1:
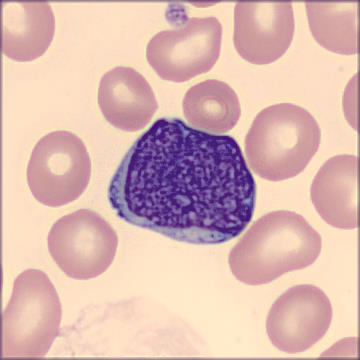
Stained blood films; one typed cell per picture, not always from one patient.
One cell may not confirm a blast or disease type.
Undifferentiated blast.
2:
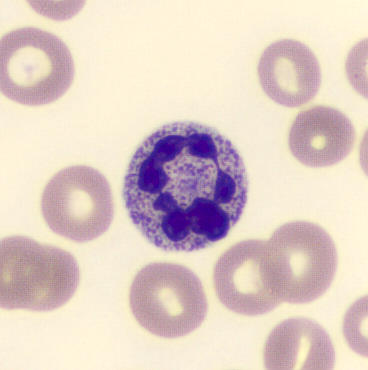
Neutrophil.
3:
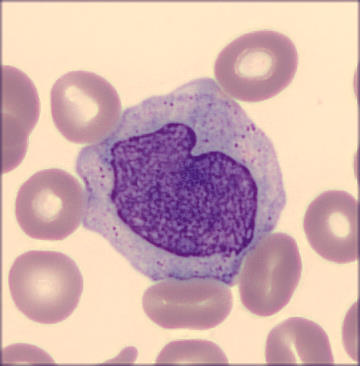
Monocyte.